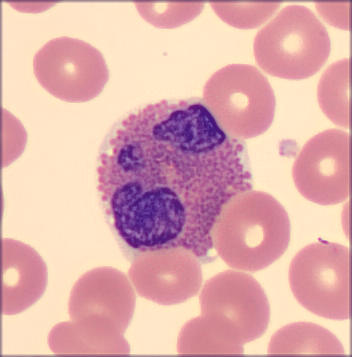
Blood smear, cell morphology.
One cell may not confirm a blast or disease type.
Classified as an eosinophil.